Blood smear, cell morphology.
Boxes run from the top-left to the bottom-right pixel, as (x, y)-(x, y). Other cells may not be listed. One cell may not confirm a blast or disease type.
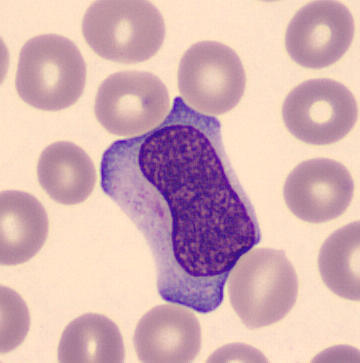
Hyperbasophilic/activated lymphocyte: (97, 95)-(260, 314)